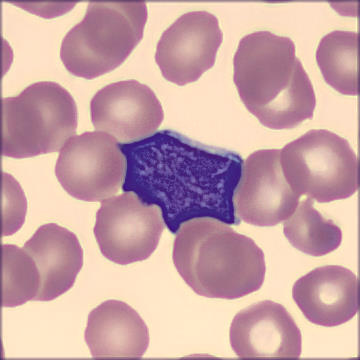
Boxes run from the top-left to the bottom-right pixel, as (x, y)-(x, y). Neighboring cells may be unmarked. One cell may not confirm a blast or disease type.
Peripheral blood smear.
(120, 127)-(244, 234): chronic lymphocytic leukemia cell